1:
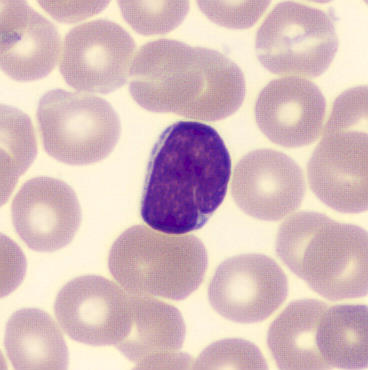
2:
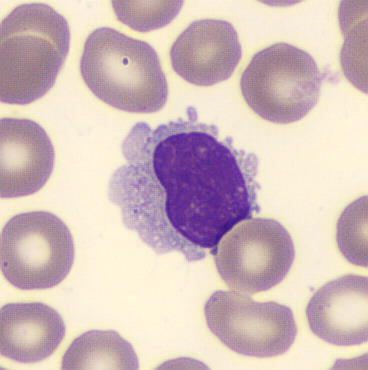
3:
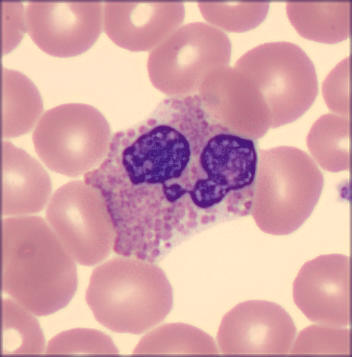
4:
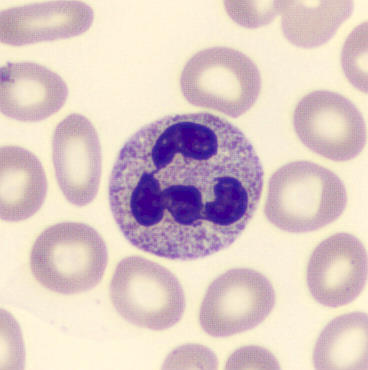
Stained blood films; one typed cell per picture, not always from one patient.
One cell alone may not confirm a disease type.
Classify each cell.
1: follicular lymphoma cell
2: large granular lymphocyte
3: eosinophil
4: neutrophil